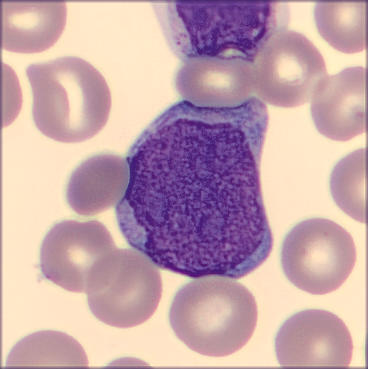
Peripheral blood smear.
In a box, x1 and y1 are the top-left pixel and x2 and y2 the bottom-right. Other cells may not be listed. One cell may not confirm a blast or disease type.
x1=113 y1=99 x2=275 y2=279: myeloblast